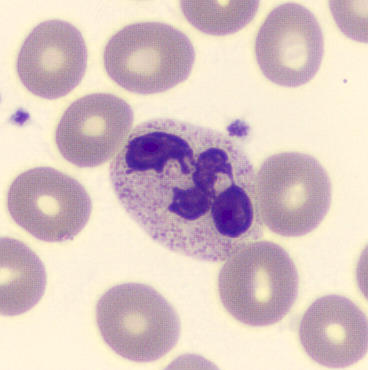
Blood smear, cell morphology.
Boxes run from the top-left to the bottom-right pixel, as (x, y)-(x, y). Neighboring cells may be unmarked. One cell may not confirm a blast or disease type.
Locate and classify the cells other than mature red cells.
Neutrophil: (108, 116)-(261, 265)